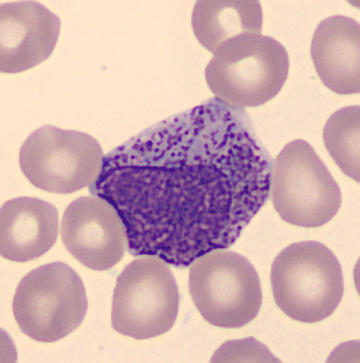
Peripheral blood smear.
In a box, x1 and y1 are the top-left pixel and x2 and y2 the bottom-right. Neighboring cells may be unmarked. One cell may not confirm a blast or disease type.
x1=88 y1=98 x2=272 y2=270: myelocyte